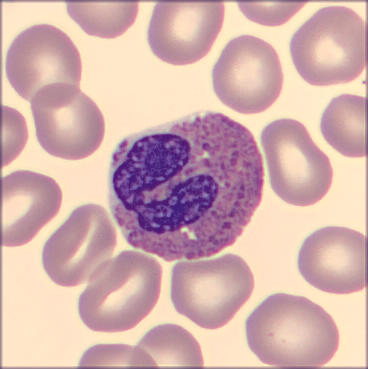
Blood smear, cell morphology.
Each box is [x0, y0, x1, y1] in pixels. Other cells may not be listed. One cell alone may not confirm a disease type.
[106, 109, 265, 263]: eosinophil